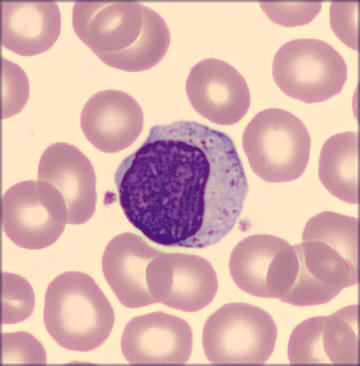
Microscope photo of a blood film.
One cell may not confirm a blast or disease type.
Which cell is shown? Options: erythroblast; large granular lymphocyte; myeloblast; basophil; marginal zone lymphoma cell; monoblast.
Large granular lymphocyte.